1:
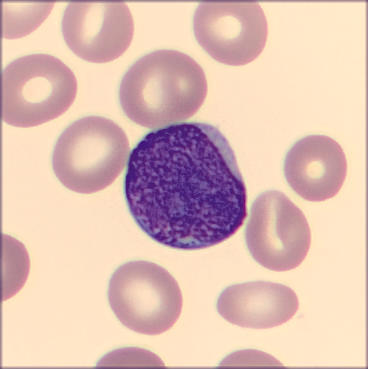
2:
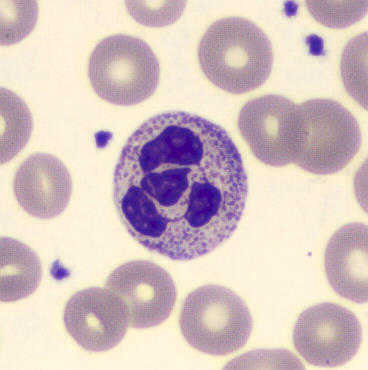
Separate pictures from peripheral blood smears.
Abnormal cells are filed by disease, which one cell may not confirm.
1: lymphoblast
2: neutrophil